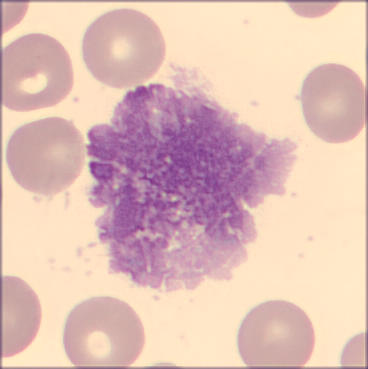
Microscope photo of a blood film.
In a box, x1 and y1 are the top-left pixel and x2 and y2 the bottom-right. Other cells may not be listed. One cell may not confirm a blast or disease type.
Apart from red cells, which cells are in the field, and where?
Lysed cell: x1=85 y1=61 x2=287 y2=294